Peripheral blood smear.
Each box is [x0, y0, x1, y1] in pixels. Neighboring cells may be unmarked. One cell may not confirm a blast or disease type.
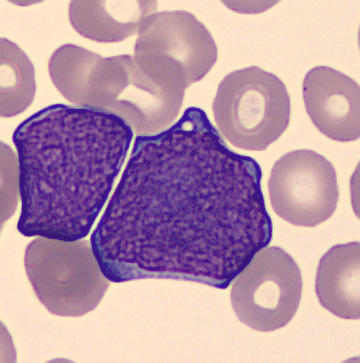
Myeloblast: [12, 101, 133, 240]
Myeloblast: [90, 107, 269, 290]